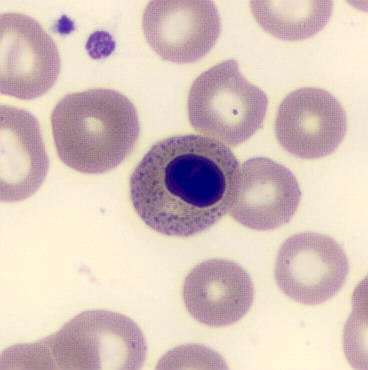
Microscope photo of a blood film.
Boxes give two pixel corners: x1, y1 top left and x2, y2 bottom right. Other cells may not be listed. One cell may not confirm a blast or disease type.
Erythroblast: x1=128 y1=133 x2=240 y2=239